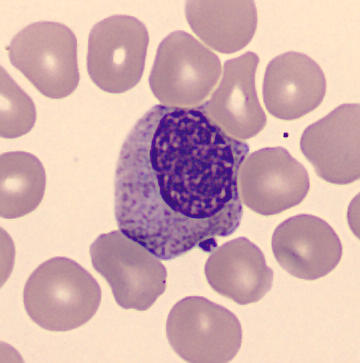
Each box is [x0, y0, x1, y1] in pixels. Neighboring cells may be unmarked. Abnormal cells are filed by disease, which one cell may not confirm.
Stained blood film.
Myelocyte: [111, 100, 247, 261]